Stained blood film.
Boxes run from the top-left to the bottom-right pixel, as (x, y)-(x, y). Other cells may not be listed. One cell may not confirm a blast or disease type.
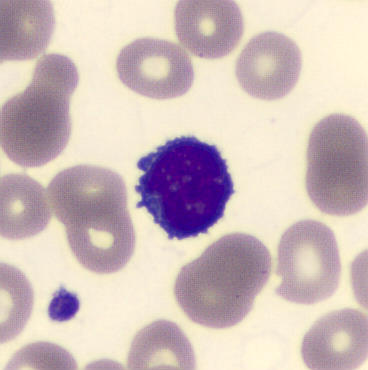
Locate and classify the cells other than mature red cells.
Lymphocyte: (133, 132)-(236, 240)